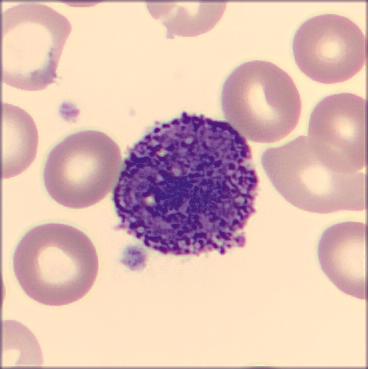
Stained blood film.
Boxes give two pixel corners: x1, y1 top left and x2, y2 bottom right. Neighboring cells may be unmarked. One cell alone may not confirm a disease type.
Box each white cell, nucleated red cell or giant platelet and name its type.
Basophil: x1=111 y1=109 x2=259 y2=258